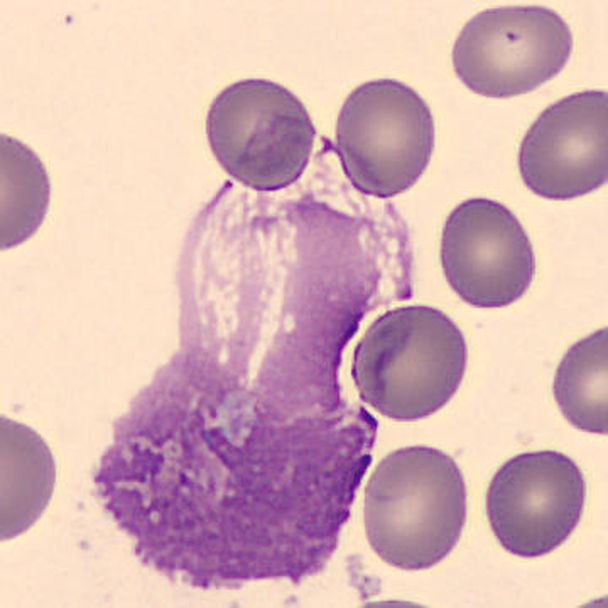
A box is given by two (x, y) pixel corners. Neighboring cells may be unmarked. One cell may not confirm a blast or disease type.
Microscope photo of a blood film.
Lysed cell: (89, 346)-(374, 598)